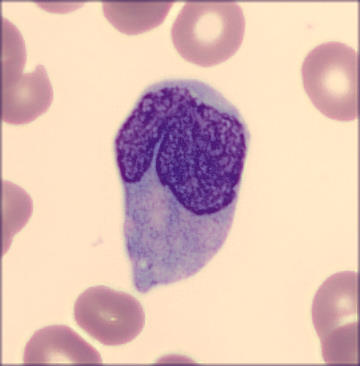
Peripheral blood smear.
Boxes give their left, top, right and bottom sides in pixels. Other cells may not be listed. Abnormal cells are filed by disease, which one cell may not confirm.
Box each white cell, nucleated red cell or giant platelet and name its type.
Monocyte: left=111, top=77, right=250, bottom=293